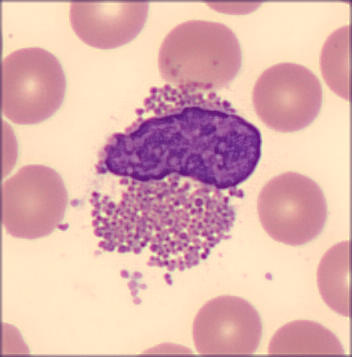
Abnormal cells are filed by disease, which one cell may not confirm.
Microscope photo of a blood film.
Eosinophil.